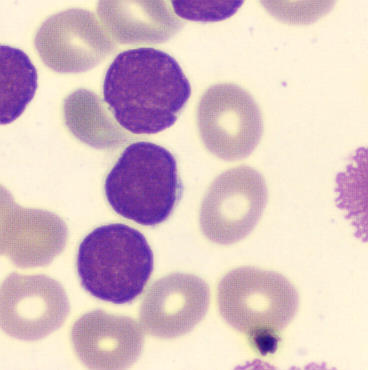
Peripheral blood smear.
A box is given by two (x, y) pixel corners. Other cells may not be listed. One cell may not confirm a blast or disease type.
Follicular lymphoma cell: (74, 222)-(154, 304)
Follicular lymphoma cell: (101, 46)-(192, 134)
Follicular lymphoma cell: (101, 140)-(183, 226)
3 cells are marked: follicular lymphoma cell (3).